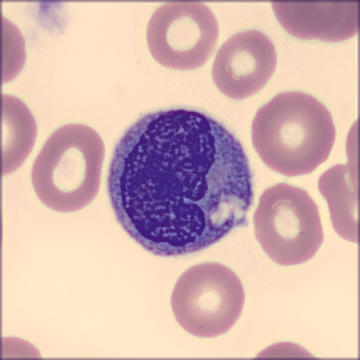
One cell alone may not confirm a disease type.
Microscope photo of a blood film.
Monocyte.